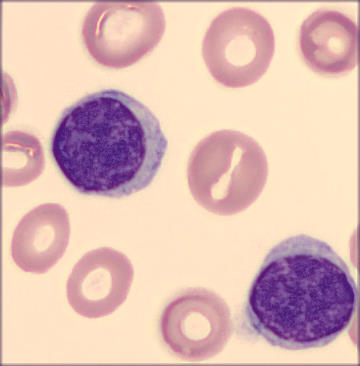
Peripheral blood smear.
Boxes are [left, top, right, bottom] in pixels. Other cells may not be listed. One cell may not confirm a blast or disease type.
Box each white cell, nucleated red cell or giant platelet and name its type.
Chronic lymphocytic leukemia cell: [50, 87, 167, 199]
Chronic lymphocytic leukemia cell: [243, 232, 353, 353]